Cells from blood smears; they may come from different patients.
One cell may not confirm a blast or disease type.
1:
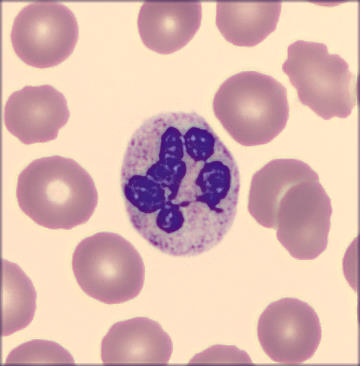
Neutrophil.
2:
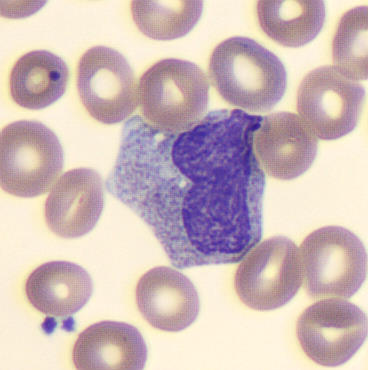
Metamyelocyte.
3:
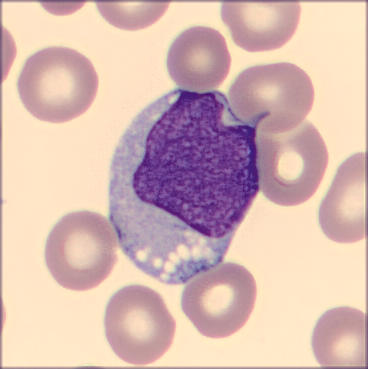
Monoblast.
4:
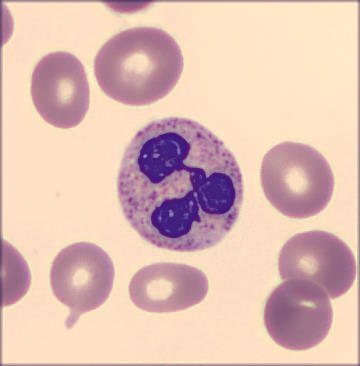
Neutrophil.
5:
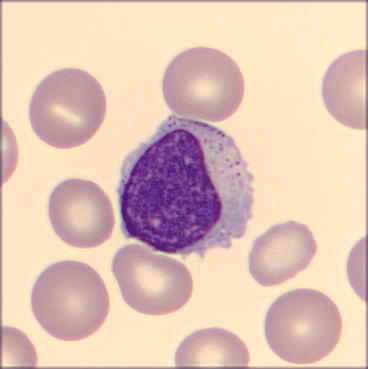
Large granular lymphocyte.
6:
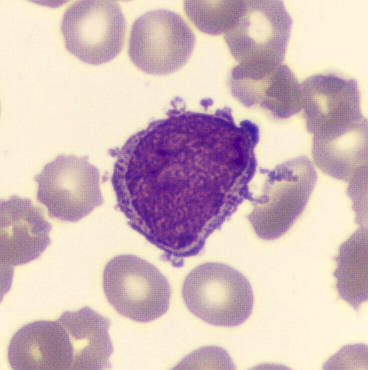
Acute promyelocytic leukemia (AML-M3) cell.